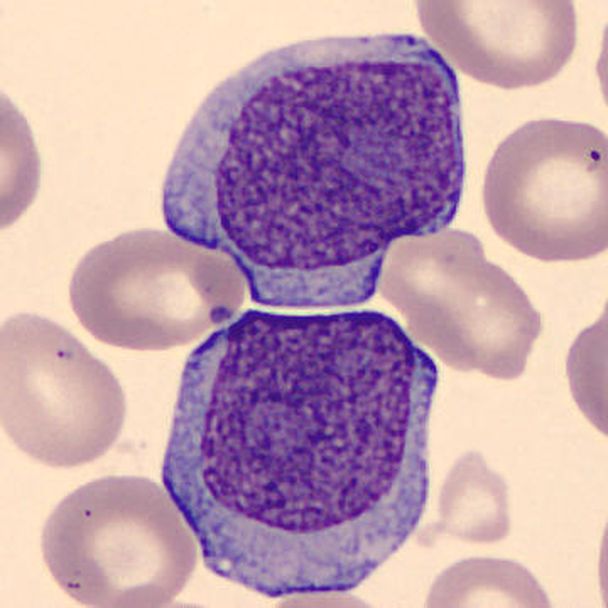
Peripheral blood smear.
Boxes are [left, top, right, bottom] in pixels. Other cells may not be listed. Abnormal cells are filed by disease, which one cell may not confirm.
Myeloblast: [159, 304, 437, 601]
Myeloblast: [162, 32, 464, 310]